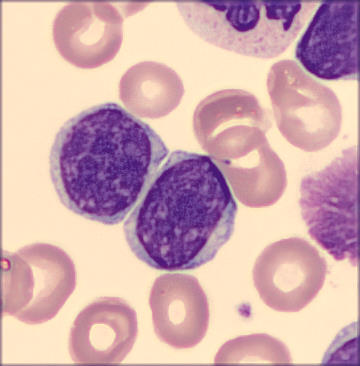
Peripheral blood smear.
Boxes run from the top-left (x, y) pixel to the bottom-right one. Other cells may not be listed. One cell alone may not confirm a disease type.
Chronic lymphocytic leukemia cell: (49, 101) to (165, 225)
Chronic lymphocytic leukemia cell: (124, 151) to (237, 272)